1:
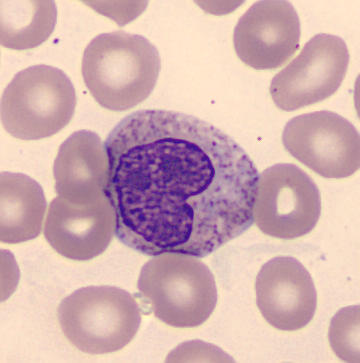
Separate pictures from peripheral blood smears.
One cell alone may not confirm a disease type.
Metamyelocyte.
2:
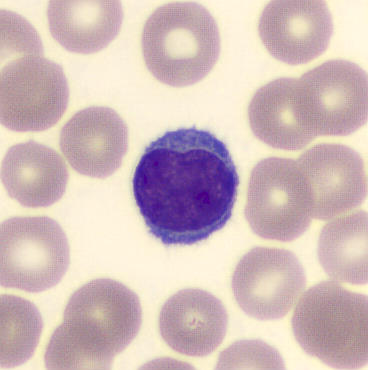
Lymphocyte.